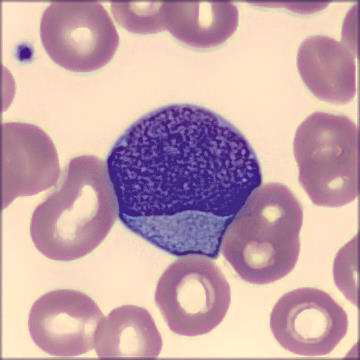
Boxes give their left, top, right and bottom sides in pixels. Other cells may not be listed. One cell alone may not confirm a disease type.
Stained blood film.
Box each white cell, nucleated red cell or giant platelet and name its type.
Myeloblast: left=104, top=102, right=263, bottom=259